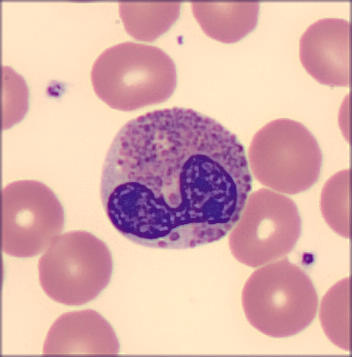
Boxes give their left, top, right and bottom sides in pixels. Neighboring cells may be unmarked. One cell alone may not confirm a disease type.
Blood smear, cell morphology.
left=99, top=103, right=251, bottom=251: eosinophil